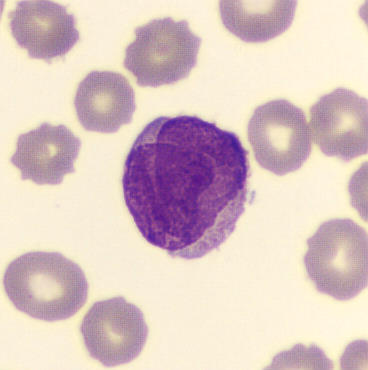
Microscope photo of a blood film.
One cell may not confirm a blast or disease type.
Cell type: acute promyelocytic leukemia (AML-M3) cell.